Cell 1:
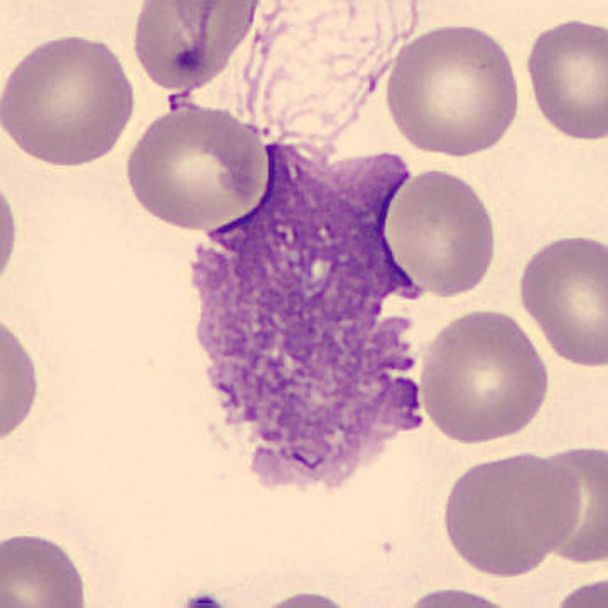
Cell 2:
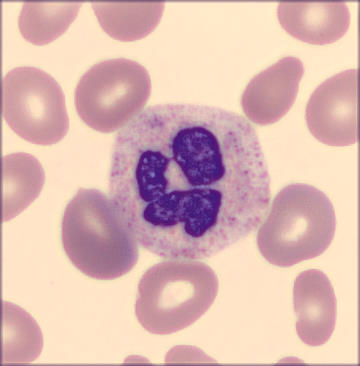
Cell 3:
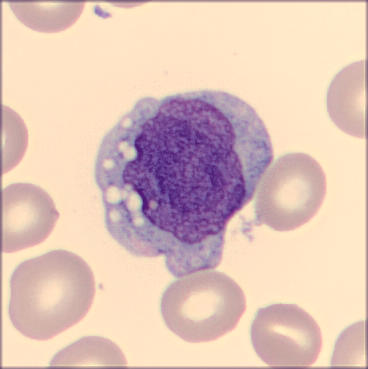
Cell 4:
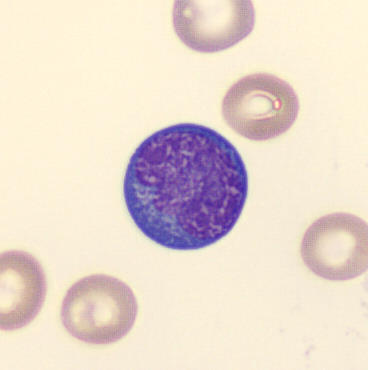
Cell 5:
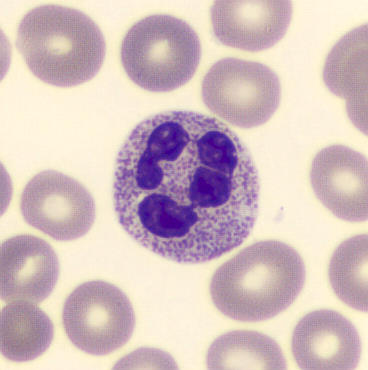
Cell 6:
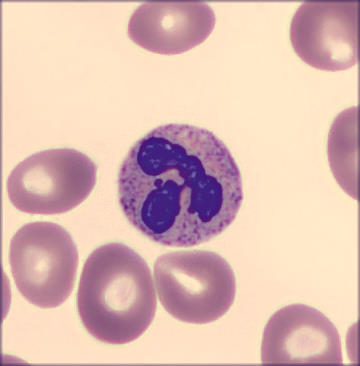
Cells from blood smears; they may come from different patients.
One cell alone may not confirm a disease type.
Cell 1: lysed cell
Cell 2: neutrophil
Cell 3: monoblast
Cell 4: hyperbasophilic/activated lymphocyte
Cell 5: neutrophil
Cell 6: neutrophil